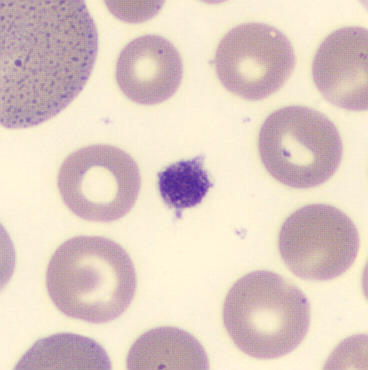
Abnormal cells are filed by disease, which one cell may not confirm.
Stained blood film.
Giant platelet.